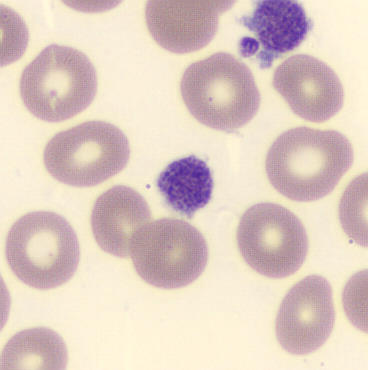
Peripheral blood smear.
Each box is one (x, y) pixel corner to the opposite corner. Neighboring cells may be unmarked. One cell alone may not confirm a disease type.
(148, 147) to (222, 212): giant platelet